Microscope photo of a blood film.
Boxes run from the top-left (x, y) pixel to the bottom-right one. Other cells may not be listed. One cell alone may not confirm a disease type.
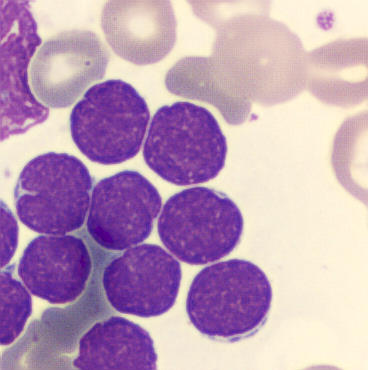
Follicular lymphoma cell: (13, 151) to (91, 233)
Follicular lymphoma cell: (20, 231) to (83, 289)
Follicular lymphoma cell: (60, 59) to (142, 153)
Follicular lymphoma cell: (78, 316) to (158, 370)
Follicular lymphoma cell: (100, 164) to (139, 239)
Follicular lymphoma cell: (105, 251) to (173, 309)
Follicular lymphoma cell: (141, 98) to (229, 186)
Follicular lymphoma cell: (156, 185) to (244, 265)
Follicular lymphoma cell: (184, 257) to (273, 343)
9 cells are marked: follicular lymphoma cell (9).